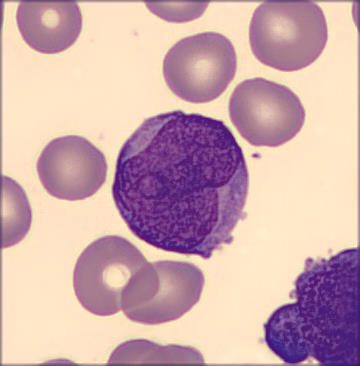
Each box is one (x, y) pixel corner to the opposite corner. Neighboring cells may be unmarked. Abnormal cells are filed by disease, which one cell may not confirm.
Microscope photo of a blood film.
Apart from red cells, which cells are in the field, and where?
Acute promyelocytic leukemia (AML-M3) cell: (110, 109) to (250, 259)
Acute promyelocytic leukemia (AML-M3) cell: (263, 245) to (359, 364)